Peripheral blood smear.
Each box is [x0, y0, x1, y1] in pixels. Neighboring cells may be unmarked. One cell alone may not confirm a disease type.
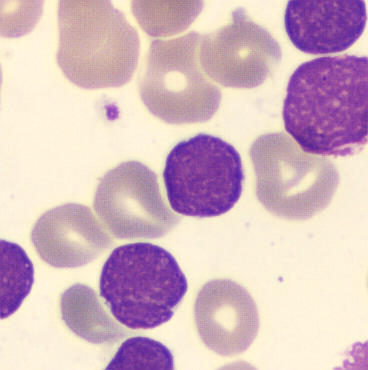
Follicular lymphoma cell: [97, 239, 188, 330]
Follicular lymphoma cell: [160, 131, 245, 218]
Lysed cell: [275, 46, 362, 154]
3 cells are marked: follicular lymphoma cell (2) and lysed cell (1).